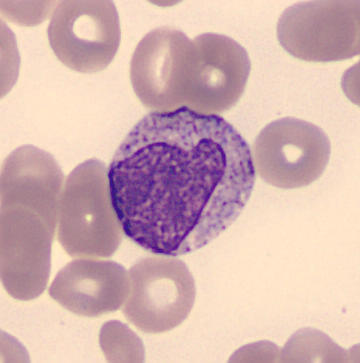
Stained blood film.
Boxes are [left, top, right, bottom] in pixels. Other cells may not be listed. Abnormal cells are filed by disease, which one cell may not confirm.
[105, 103, 256, 256]: metamyelocyte